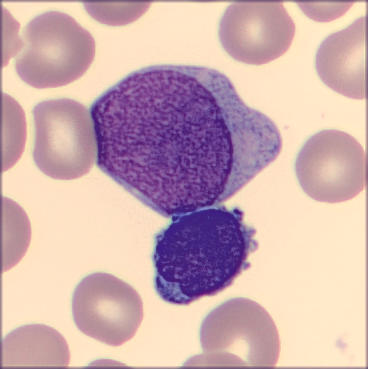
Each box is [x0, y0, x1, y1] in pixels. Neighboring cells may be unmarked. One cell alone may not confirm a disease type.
Microscope photo of a blood film.
Myeloblast: [86, 61, 279, 219]
Lymphocyte: [151, 222, 245, 294]